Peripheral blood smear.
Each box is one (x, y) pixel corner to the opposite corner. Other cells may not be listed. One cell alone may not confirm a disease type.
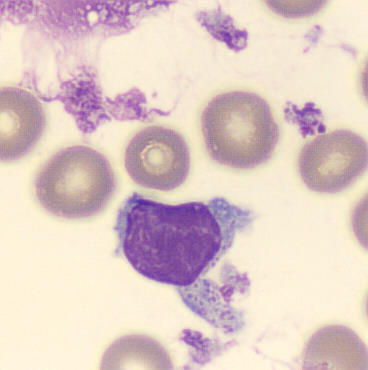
Large granular lymphocyte: (111, 189) to (251, 297)